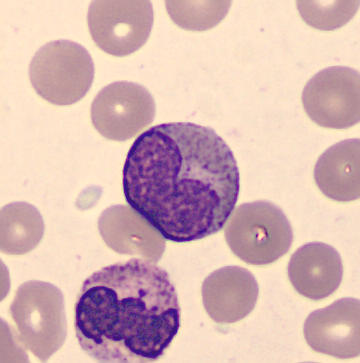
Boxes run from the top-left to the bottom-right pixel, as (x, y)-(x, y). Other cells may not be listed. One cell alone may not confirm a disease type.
Peripheral blood smear.
Metamyelocyte: (120, 120)-(241, 243)